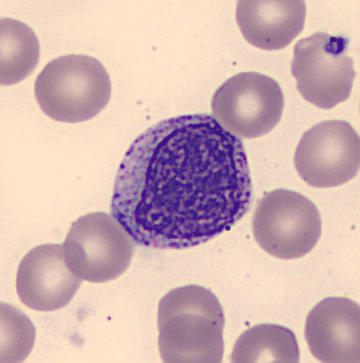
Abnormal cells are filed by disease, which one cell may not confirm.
Stained blood film.
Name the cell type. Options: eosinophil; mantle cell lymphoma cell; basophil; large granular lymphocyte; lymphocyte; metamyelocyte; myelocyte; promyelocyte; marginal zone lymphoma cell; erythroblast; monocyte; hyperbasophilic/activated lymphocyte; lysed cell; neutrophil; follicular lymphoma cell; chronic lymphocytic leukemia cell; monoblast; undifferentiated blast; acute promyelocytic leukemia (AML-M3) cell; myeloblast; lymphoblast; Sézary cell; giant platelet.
Myelocyte.